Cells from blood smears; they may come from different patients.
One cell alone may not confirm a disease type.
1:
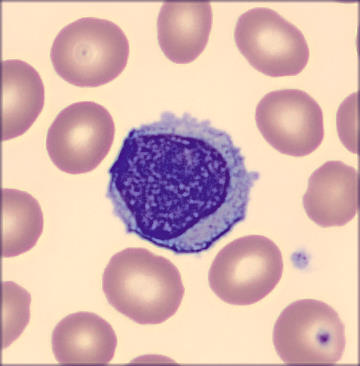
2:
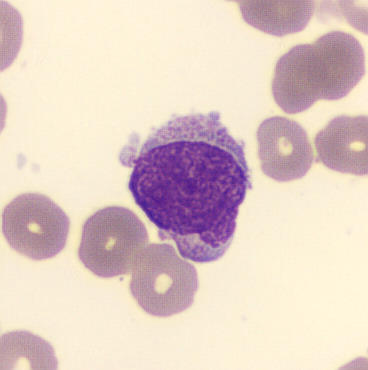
1: marginal zone lymphoma cell
2: acute promyelocytic leukemia (AML-M3) cell